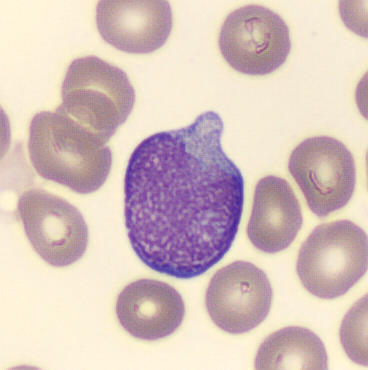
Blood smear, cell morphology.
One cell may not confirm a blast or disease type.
Undifferentiated blast.